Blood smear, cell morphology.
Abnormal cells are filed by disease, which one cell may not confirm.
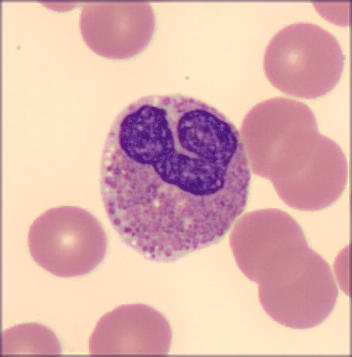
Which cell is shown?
The cell is an eosinophil.